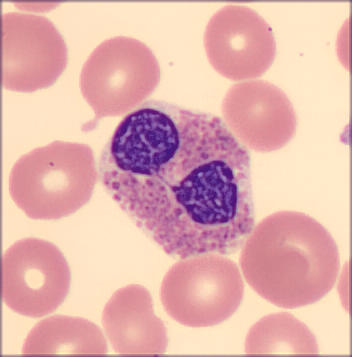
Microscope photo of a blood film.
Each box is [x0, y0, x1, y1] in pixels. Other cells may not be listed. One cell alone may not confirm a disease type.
[98, 99, 255, 260]: eosinophil